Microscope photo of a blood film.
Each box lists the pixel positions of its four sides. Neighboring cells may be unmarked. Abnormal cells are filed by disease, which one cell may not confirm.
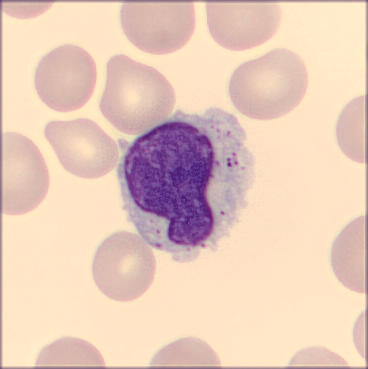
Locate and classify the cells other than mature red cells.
Large granular lymphocyte: left=116, top=107, right=254, bottom=264